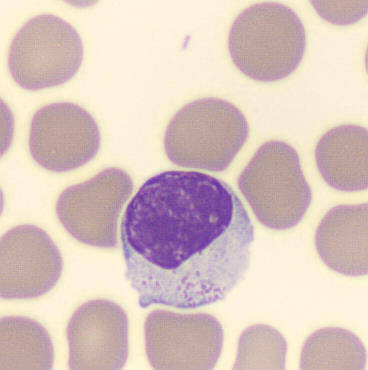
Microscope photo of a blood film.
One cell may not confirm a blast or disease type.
This is a large granular lymphocyte.